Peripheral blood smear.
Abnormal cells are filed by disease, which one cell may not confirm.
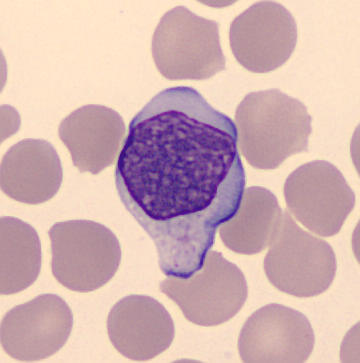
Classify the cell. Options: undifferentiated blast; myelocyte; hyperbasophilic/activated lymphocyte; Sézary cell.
Hyperbasophilic/activated lymphocyte.